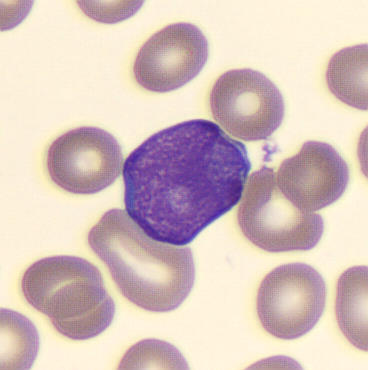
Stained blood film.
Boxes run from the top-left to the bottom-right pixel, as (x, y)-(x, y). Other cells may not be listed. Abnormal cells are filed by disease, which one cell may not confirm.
Lymphoblast: (121, 116)-(252, 247)